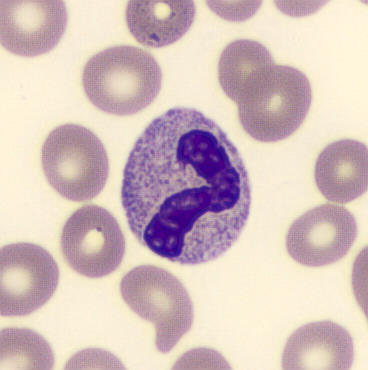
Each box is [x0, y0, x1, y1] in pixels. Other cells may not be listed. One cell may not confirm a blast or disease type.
Microscope photo of a blood film.
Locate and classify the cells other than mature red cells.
Neutrophil: [118, 105, 257, 268]